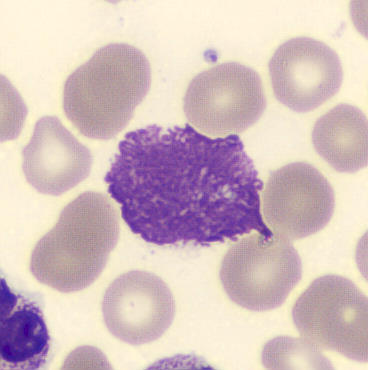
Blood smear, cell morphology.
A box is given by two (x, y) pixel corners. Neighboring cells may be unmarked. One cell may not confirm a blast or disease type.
Lysed cell: (103, 120)-(264, 254)